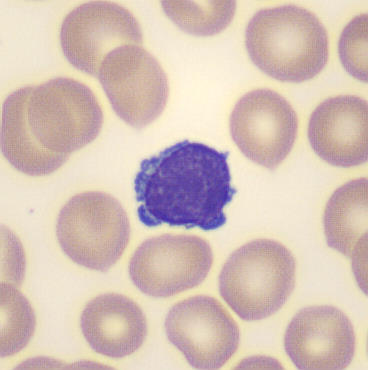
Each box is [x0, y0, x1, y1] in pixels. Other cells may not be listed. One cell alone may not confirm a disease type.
Stained blood film.
Chronic lymphocytic leukemia cell: [129, 134, 238, 234]